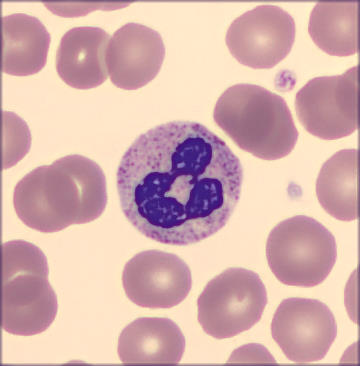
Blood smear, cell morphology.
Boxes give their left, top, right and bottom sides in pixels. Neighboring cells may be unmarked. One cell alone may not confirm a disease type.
Neutrophil: left=114, top=119, right=244, bottom=247